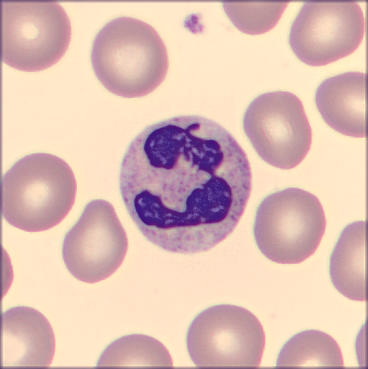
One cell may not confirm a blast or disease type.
Stained blood film.
The cell is a neutrophil.